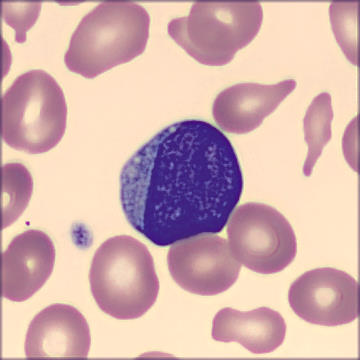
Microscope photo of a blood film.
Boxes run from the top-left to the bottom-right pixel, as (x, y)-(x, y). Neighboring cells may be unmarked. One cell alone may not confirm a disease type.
Undifferentiated blast: (118, 117)-(246, 248)